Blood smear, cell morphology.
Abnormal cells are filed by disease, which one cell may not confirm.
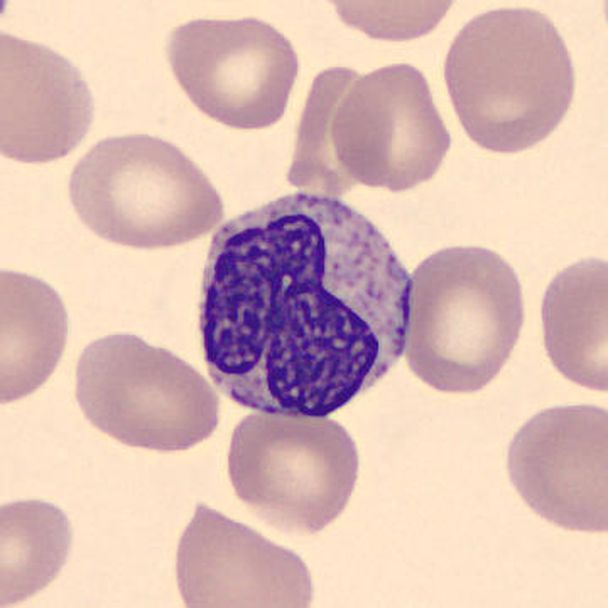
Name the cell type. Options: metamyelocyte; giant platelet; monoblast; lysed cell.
Metamyelocyte.